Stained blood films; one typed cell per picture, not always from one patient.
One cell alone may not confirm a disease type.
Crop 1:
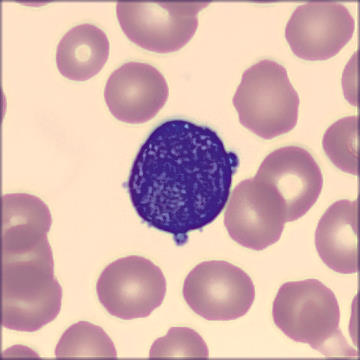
Lymphoblast.
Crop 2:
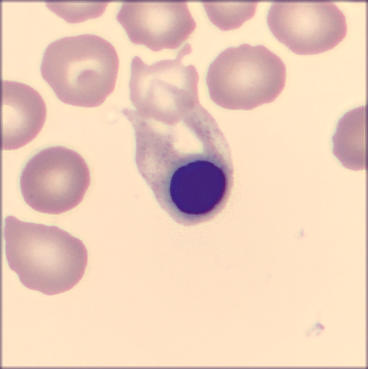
Erythroblast.
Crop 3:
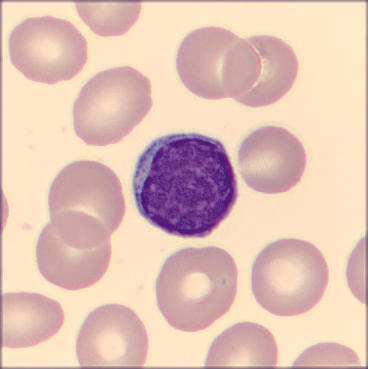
Lymphocyte.
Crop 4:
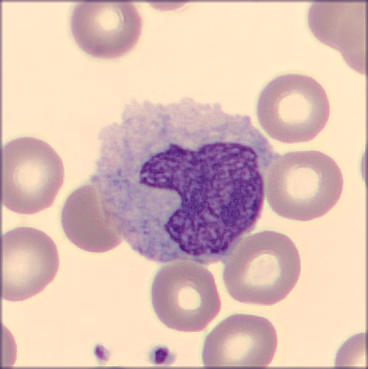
Monocyte.
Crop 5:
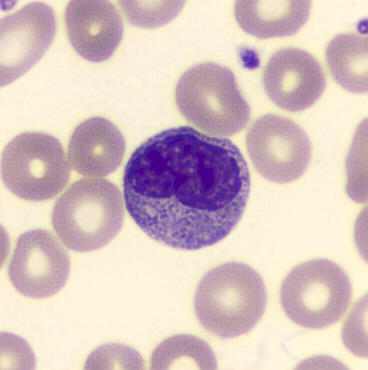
Metamyelocyte.
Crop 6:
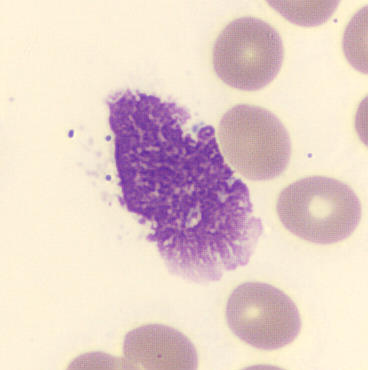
Lysed cell.
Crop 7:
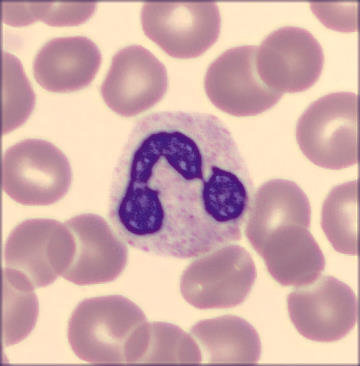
Neutrophil.
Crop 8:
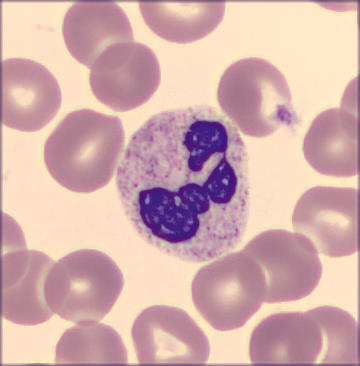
Neutrophil.